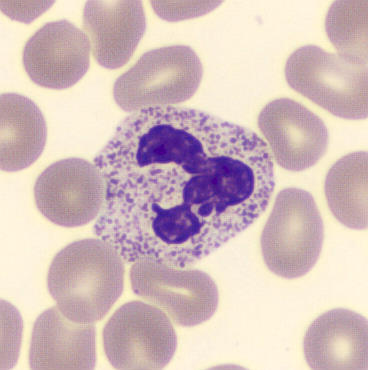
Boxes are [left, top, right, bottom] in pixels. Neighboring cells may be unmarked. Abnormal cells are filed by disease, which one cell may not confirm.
Peripheral blood smear.
[90, 100, 276, 275]: neutrophil